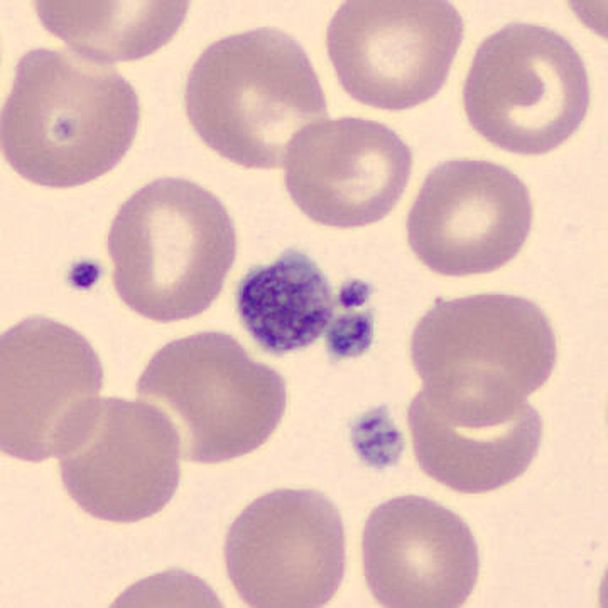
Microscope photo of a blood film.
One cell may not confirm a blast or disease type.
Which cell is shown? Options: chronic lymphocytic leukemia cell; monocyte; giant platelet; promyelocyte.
Giant platelet.